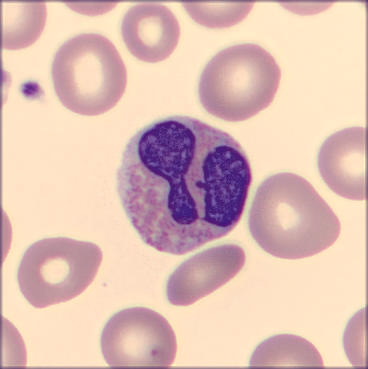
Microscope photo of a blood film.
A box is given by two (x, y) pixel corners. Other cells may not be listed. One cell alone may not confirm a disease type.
Eosinophil: (114, 115)-(252, 256)